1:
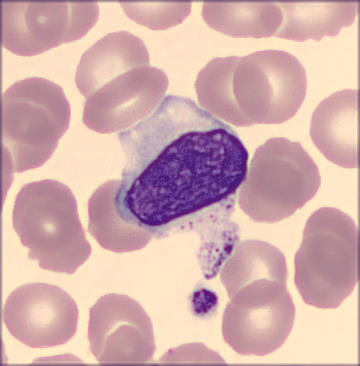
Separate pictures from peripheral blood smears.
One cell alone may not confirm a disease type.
Large granular lymphocyte.
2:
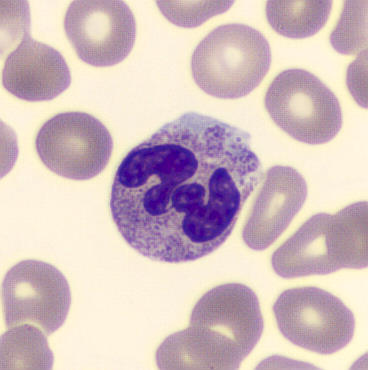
Neutrophil.
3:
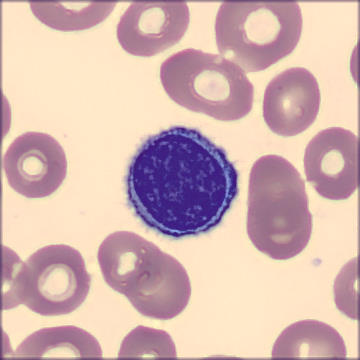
Lymphocyte.